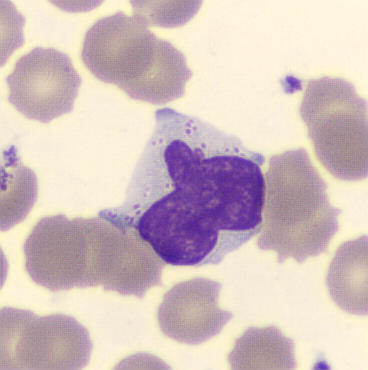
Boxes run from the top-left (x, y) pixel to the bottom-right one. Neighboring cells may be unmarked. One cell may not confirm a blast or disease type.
Peripheral blood smear.
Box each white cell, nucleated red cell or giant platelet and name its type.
Large granular lymphocyte: (122, 107) to (267, 269)